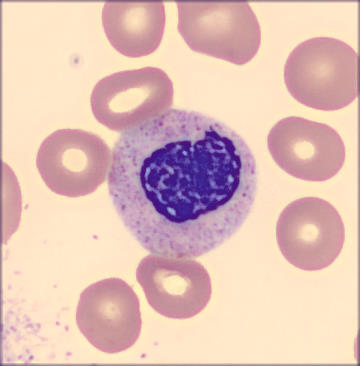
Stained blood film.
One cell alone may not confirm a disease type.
Classified as a neutrophil.